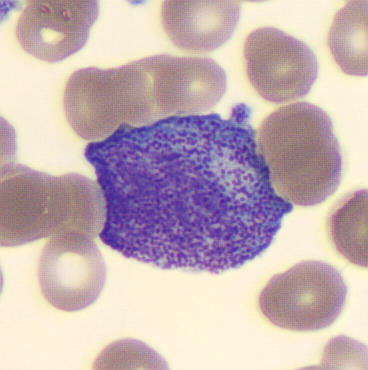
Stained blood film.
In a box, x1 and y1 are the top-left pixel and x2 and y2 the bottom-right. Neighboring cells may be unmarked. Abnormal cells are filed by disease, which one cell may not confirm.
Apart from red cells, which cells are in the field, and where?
Promyelocyte: x1=86 y1=103 x2=294 y2=277